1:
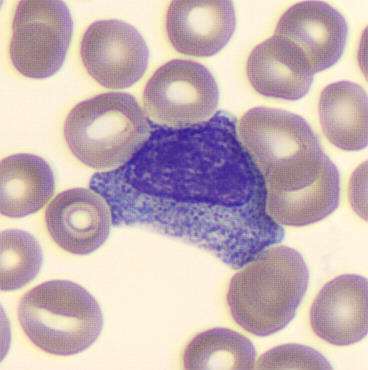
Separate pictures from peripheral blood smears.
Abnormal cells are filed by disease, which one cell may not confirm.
Myelocyte.
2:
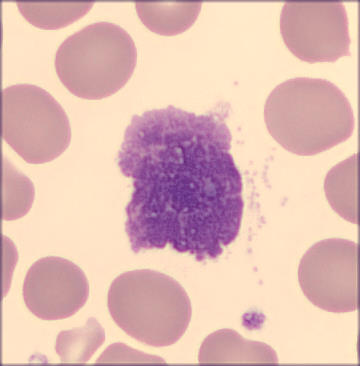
Lysed cell.
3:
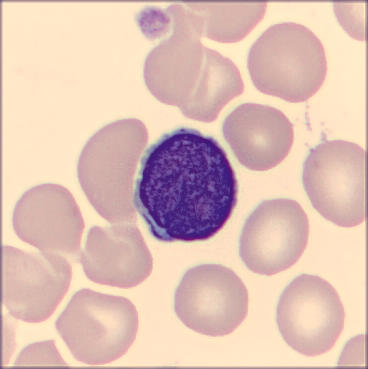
Sézary cell.
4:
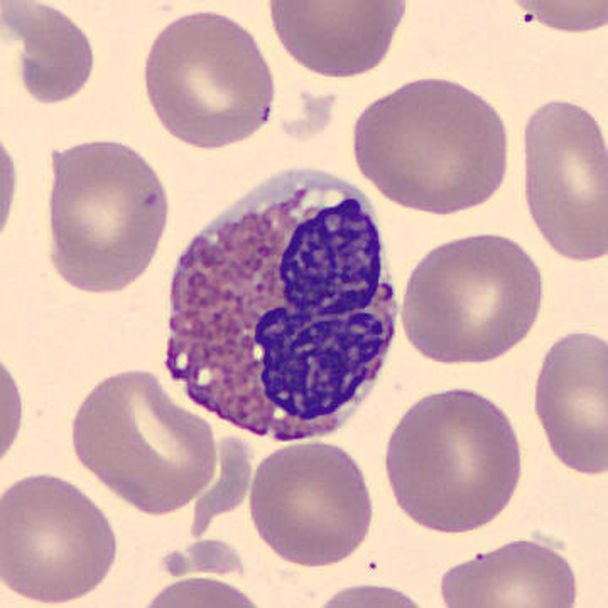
Eosinophil.
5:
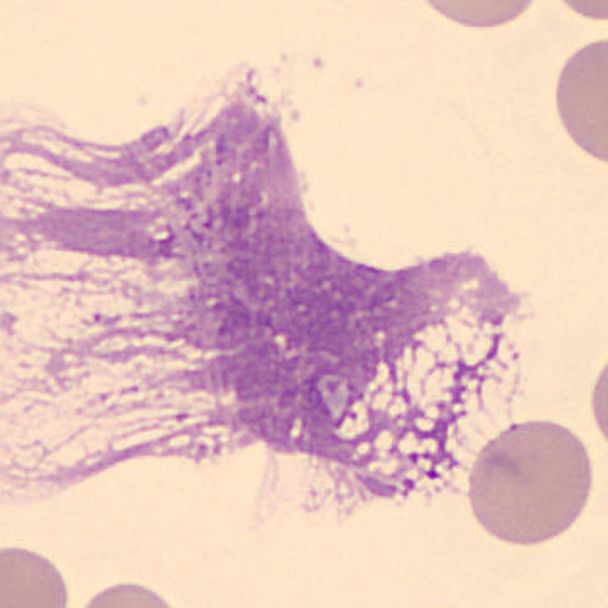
Lysed cell.
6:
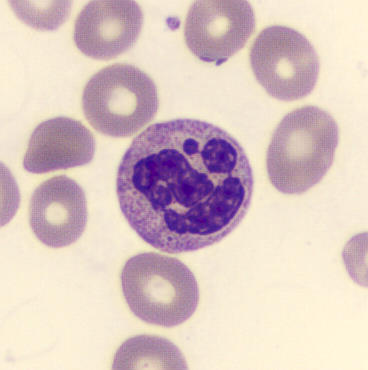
Neutrophil.